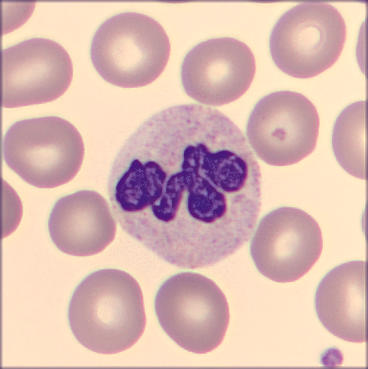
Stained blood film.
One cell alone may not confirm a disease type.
Cell type: neutrophil.